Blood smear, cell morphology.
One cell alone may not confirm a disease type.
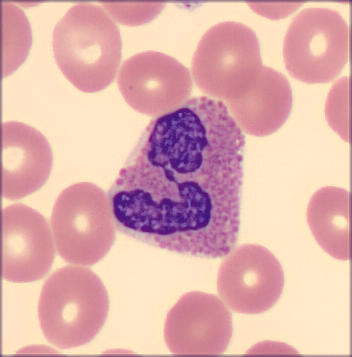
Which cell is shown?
Eosinophil.